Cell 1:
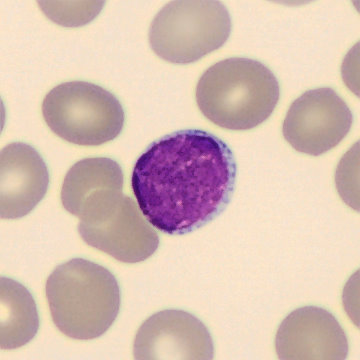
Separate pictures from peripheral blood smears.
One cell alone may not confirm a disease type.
Chronic lymphocytic leukemia cell.
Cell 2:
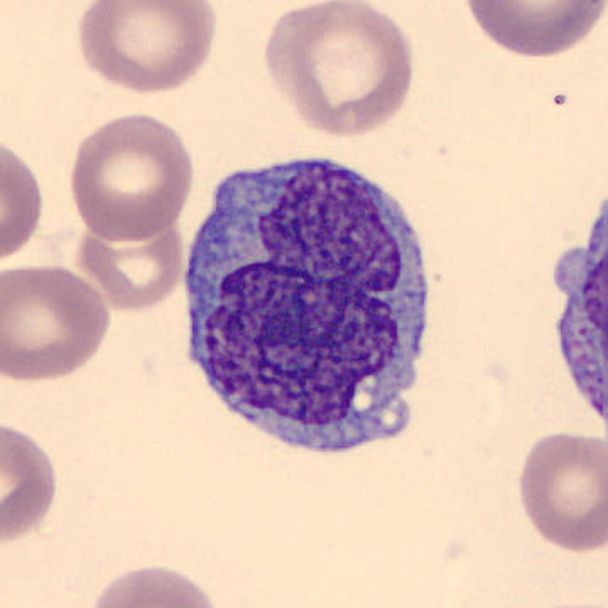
Monoblast.
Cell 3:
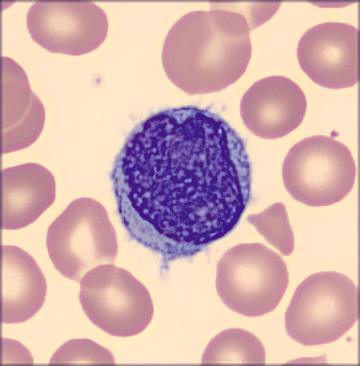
Marginal zone lymphoma cell.
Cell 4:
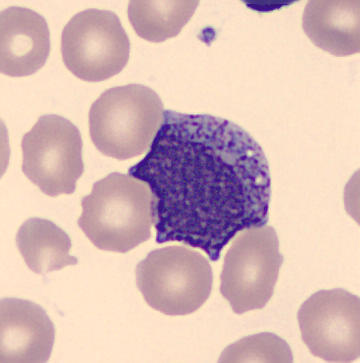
Myelocyte.
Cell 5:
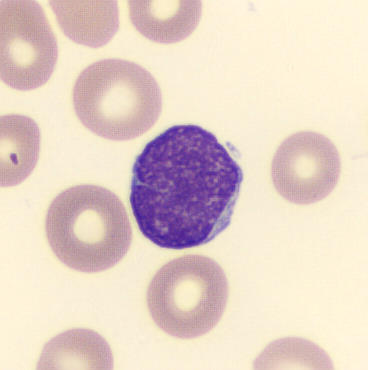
Mantle cell lymphoma cell.
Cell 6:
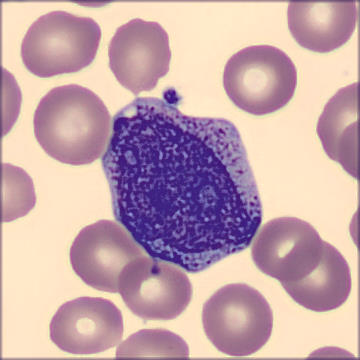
Acute promyelocytic leukemia (AML-M3) cell.